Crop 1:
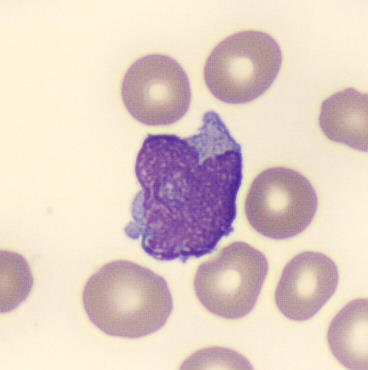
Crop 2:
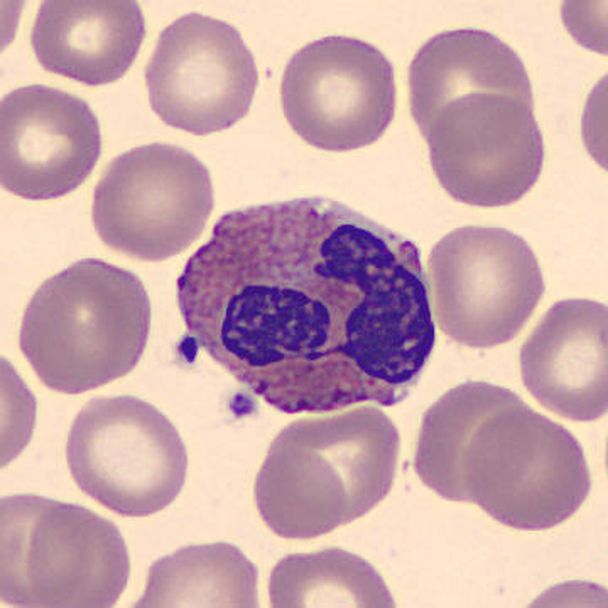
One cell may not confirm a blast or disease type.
Stained blood films; one typed cell per picture, not always from one patient.
Crop 1: undifferentiated blast
Crop 2: eosinophil